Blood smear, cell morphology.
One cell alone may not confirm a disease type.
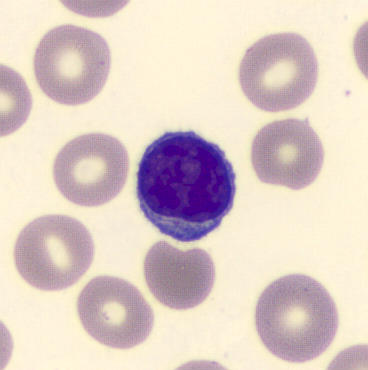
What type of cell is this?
The cell is a lymphocyte.